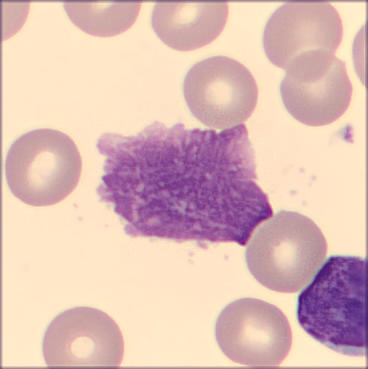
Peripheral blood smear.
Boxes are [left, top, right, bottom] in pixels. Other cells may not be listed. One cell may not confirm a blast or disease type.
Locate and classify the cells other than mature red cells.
Lysed cell: [96, 118, 268, 248]
Marginal zone lymphoma cell: [294, 242, 368, 346]